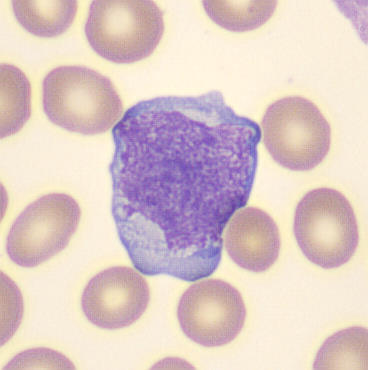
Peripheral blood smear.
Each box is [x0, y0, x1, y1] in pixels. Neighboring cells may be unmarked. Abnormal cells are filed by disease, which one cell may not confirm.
[104, 84, 261, 283]: myeloblast
[324, 0, 368, 56]: myeloblast